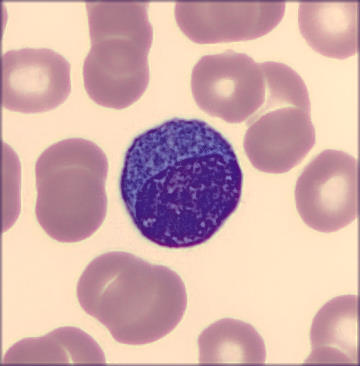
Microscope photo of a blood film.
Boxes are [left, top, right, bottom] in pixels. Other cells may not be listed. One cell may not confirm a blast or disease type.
Hyperbasophilic/activated lymphocyte: [116, 115, 245, 248]